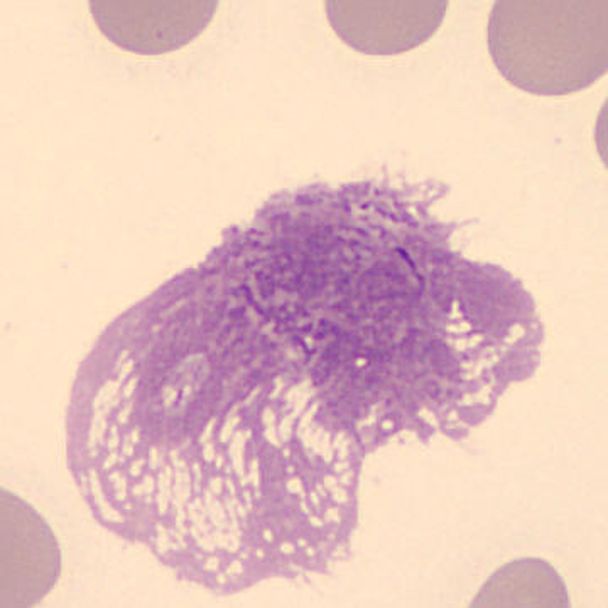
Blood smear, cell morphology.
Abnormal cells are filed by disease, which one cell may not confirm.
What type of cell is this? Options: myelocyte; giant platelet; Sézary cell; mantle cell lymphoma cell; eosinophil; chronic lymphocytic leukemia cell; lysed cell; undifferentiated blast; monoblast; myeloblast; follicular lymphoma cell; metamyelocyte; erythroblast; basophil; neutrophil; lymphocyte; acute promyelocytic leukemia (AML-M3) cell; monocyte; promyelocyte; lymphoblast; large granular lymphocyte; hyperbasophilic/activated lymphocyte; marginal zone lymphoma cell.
The cell is a lysed cell.